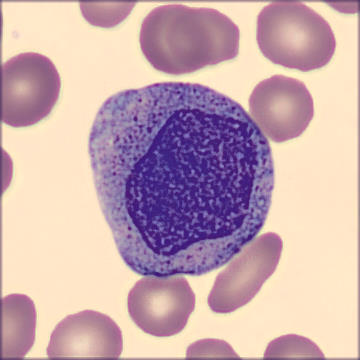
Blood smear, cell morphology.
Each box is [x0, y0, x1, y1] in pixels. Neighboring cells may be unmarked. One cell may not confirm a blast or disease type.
Acute promyelocytic leukemia (AML-M3) cell: [87, 77, 277, 279]